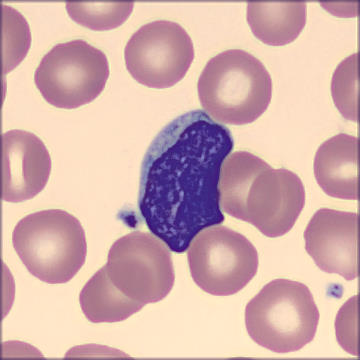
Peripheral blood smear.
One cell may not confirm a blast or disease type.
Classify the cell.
This is a chronic lymphocytic leukemia cell.